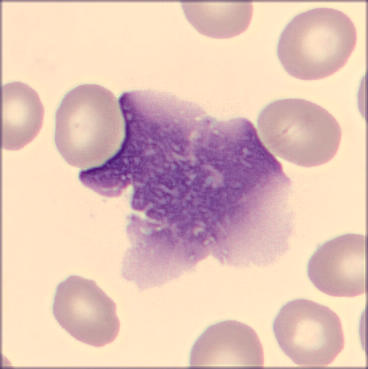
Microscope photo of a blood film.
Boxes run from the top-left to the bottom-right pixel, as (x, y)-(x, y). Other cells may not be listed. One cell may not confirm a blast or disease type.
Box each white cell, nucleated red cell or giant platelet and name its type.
Lysed cell: (79, 95)-(291, 285)